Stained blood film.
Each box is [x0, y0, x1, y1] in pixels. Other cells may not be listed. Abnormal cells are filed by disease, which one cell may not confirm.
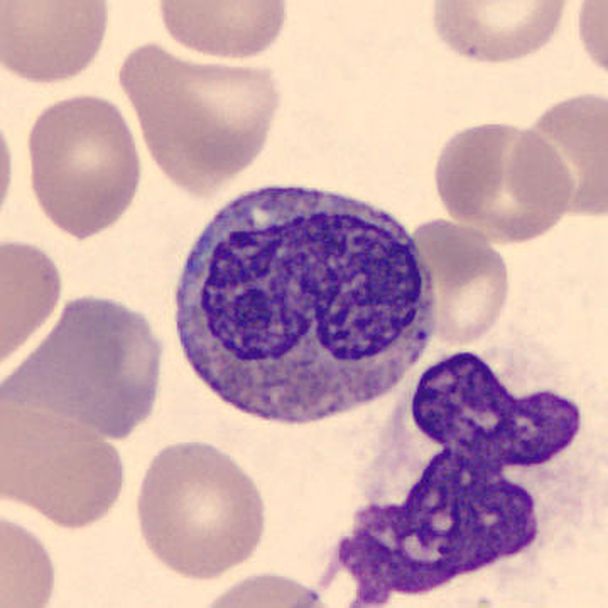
Metamyelocyte: [173, 176, 436, 424]